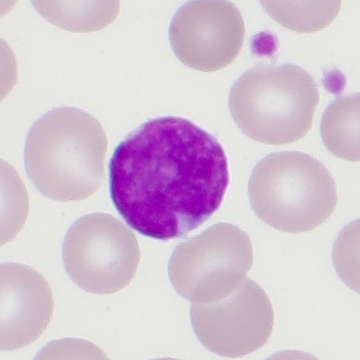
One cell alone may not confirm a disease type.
Peripheral blood smear.
Cell type: follicular lymphoma cell.